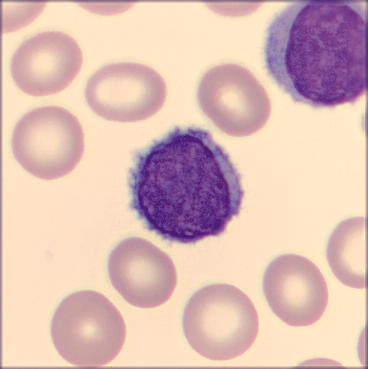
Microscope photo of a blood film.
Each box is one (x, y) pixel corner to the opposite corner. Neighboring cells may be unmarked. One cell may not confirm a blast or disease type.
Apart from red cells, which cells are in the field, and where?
Marginal zone lymphoma cell: (126, 124) to (244, 244)
Marginal zone lymphoma cell: (255, 0) to (364, 113)